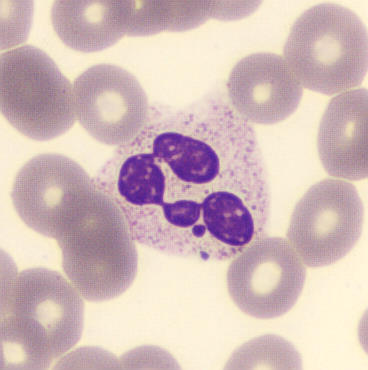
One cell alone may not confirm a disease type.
Microscope photo of a blood film.
Classified as a neutrophil.